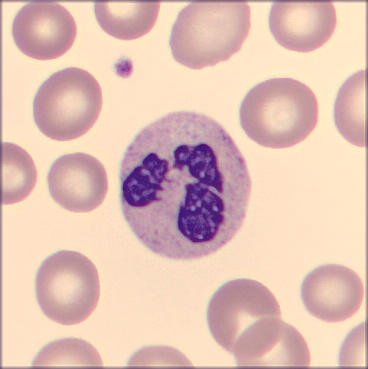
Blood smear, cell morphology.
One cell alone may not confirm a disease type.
Cell type: neutrophil.